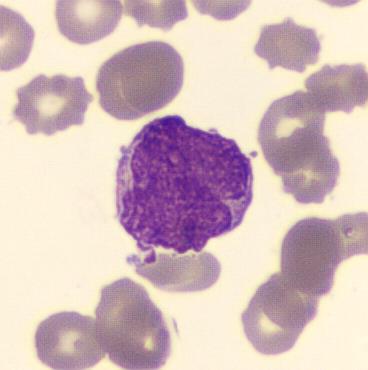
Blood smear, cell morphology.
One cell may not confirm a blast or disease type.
Acute promyelocytic leukemia (AML-M3) cell.